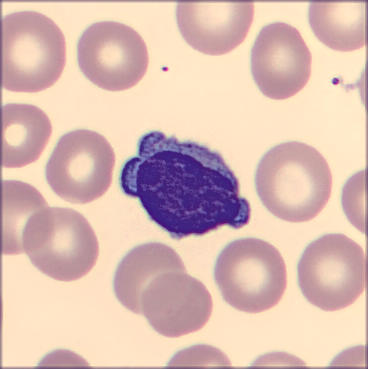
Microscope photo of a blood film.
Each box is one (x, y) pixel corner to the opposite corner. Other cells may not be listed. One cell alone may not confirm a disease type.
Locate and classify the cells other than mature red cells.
Lymphocyte: (120, 128) to (245, 241)